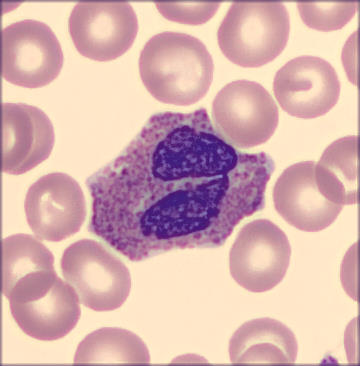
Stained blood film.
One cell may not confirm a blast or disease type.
Eosinophil.